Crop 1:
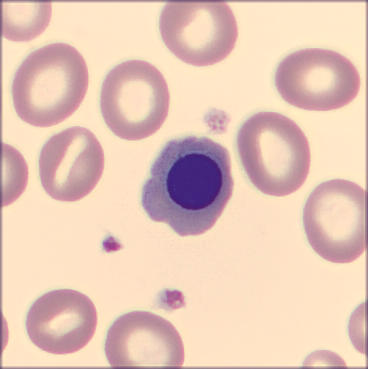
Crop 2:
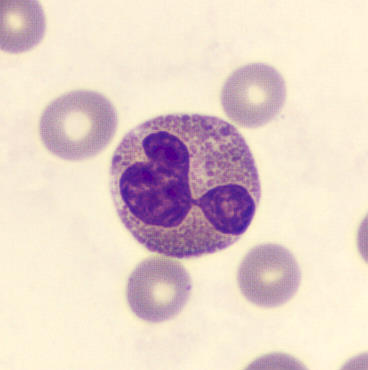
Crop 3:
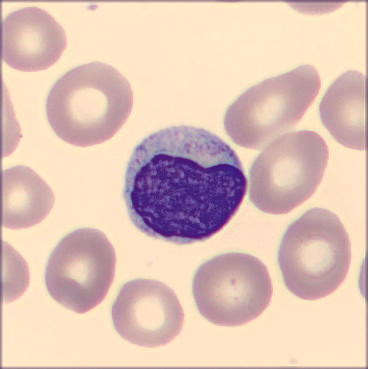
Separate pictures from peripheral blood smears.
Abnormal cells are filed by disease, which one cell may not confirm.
Crop 1: erythroblast
Crop 2: eosinophil
Crop 3: large granular lymphocyte